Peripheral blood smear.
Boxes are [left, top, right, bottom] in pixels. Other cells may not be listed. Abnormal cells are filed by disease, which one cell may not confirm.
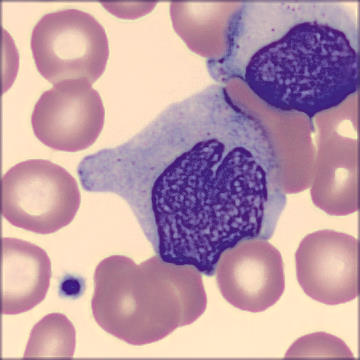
[92, 88, 288, 277]: monocyte